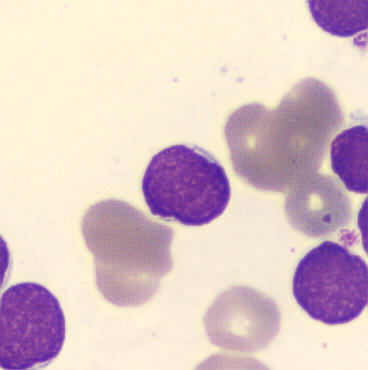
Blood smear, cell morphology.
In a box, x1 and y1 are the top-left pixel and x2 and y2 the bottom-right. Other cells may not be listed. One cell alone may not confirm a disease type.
Follicular lymphoma cell: x1=3 y1=284 x2=76 y2=370
Follicular lymphoma cell: x1=140 y1=140 x2=230 y2=227
Follicular lymphoma cell: x1=294 y1=224 x2=368 y2=320
3 cells are marked: follicular lymphoma cell (3).